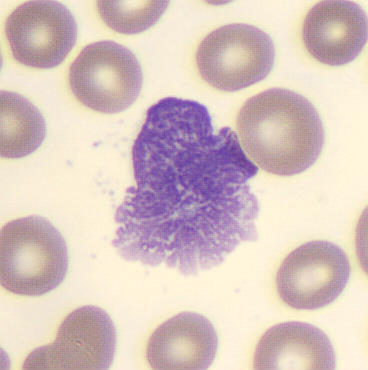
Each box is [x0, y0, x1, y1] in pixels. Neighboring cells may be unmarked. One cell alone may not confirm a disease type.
Stained blood film.
Lysed cell: [111, 94, 260, 276]